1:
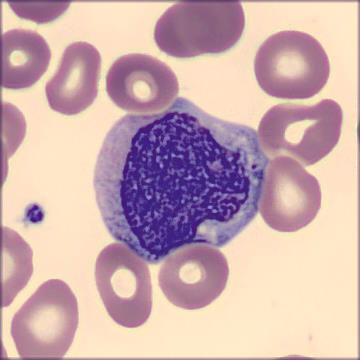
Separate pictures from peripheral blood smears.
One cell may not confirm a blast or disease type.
Acute promyelocytic leukemia (AML-M3) cell.
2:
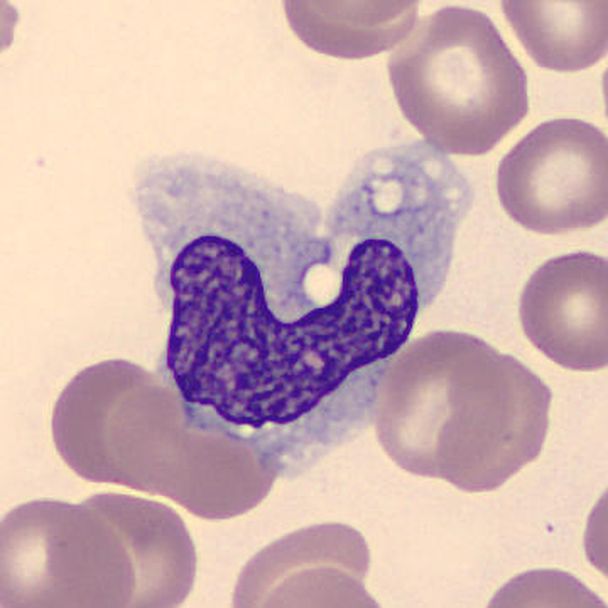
Monocyte.
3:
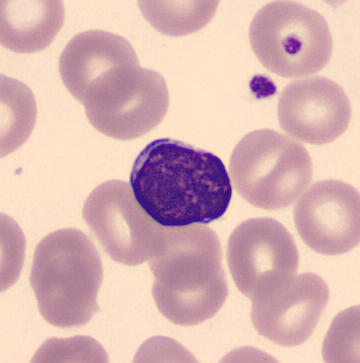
Chronic lymphocytic leukemia cell.
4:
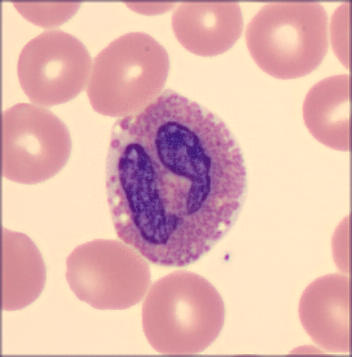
Eosinophil.
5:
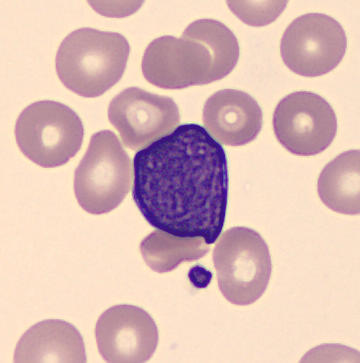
Lymphoblast.
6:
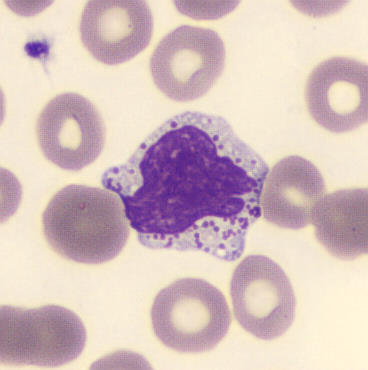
Large granular lymphocyte.